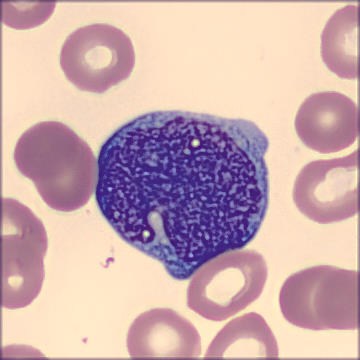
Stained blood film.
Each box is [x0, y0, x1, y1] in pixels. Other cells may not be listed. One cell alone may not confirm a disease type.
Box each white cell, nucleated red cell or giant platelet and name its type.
Undifferentiated blast: [92, 104, 271, 280]